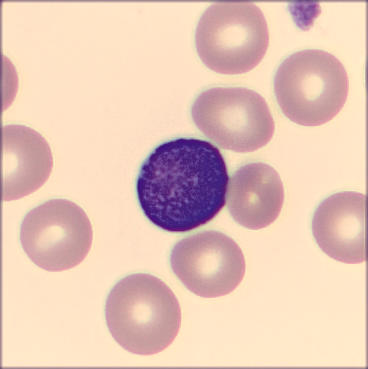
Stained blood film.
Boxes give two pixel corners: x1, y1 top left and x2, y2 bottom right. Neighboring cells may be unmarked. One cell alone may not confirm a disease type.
Lymphoblast: x1=133 y1=134 x2=229 y2=232